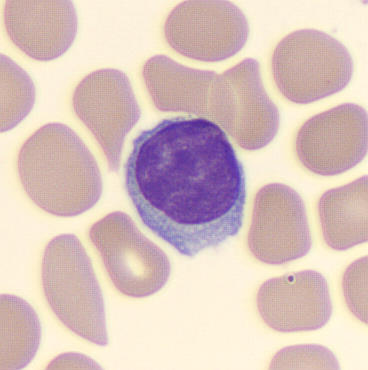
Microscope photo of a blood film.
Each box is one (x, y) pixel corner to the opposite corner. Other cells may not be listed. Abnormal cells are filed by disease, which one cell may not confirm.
(123, 113) to (251, 259): chronic lymphocytic leukemia cell